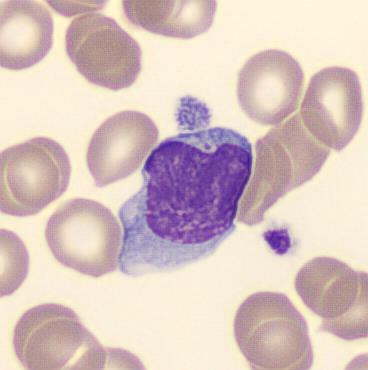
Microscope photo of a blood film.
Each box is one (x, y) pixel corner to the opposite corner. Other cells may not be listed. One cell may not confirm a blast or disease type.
(115, 118) to (259, 279): hyperbasophilic/activated lymphocyte